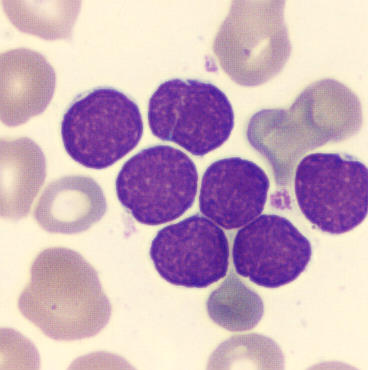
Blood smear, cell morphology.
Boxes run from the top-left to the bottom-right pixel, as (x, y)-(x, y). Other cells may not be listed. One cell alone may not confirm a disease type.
5 cells are marked: follicular lymphoma cell (5).
Follicular lymphoma cell: (58, 85)-(144, 168)
Follicular lymphoma cell: (135, 216)-(225, 279)
Follicular lymphoma cell: (145, 77)-(236, 156)
Follicular lymphoma cell: (198, 155)-(269, 228)
Follicular lymphoma cell: (230, 214)-(314, 287)